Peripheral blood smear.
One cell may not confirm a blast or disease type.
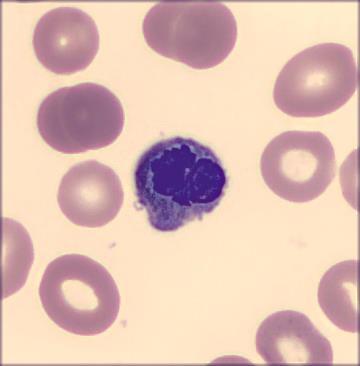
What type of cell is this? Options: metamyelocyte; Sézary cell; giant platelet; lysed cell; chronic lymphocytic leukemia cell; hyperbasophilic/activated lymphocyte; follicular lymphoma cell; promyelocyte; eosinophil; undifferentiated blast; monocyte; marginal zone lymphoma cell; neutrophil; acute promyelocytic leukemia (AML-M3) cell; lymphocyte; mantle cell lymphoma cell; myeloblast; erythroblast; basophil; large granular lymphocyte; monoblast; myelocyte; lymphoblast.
Erythroblast.